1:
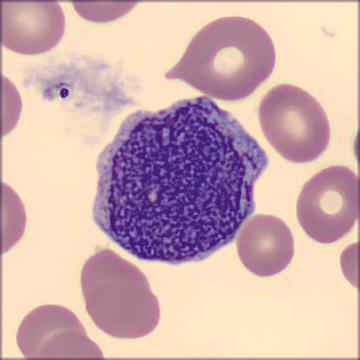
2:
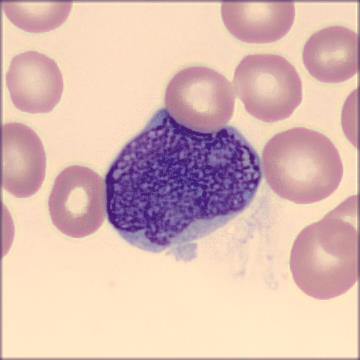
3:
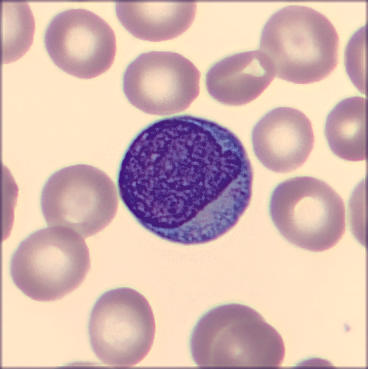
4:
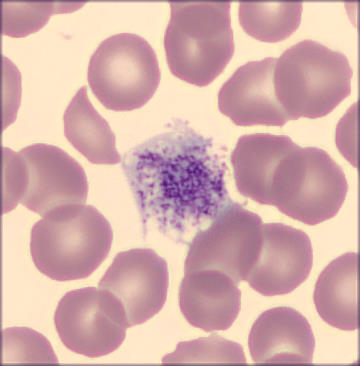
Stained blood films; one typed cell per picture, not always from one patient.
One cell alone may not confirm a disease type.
1: acute promyelocytic leukemia (AML-M3) cell
2: undifferentiated blast
3: myeloblast
4: giant platelet